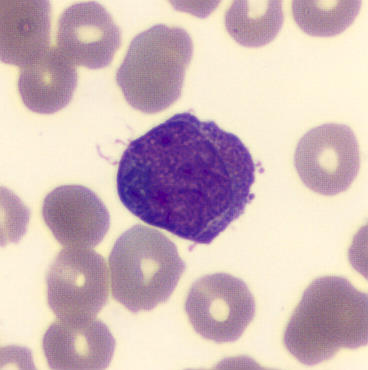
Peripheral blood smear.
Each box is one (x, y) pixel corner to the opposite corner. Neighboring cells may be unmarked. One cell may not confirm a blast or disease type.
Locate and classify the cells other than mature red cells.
Acute promyelocytic leukemia (AML-M3) cell: (115, 109) to (258, 246)